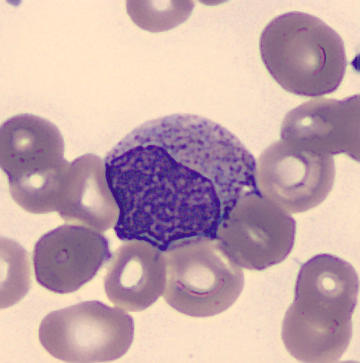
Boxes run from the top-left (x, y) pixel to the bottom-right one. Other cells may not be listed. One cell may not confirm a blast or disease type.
Microscope photo of a blood film.
(102, 112) to (252, 253): myelocyte